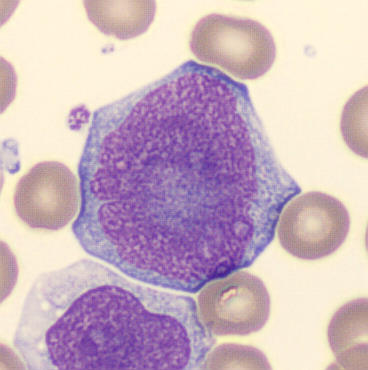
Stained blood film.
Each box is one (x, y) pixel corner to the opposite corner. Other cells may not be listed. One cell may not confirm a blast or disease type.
Monoblast: (21, 237) to (203, 370)
Monoblast: (74, 56) to (296, 295)